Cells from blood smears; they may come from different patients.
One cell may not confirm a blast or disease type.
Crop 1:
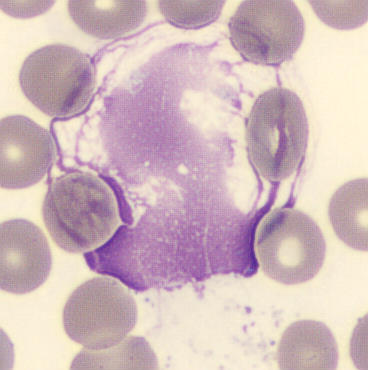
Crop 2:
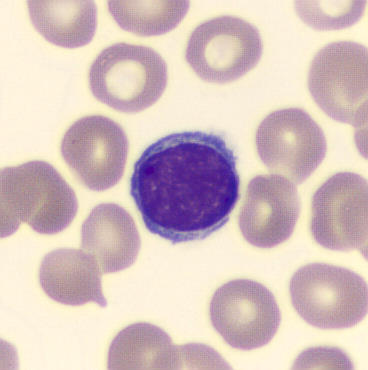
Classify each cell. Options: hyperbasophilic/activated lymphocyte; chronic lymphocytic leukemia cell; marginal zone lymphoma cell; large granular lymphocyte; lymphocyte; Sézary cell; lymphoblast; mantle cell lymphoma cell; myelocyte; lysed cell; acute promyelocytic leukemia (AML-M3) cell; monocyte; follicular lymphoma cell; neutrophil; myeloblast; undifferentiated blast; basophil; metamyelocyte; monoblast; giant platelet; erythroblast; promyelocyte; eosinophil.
Crop 1: lysed cell
Crop 2: marginal zone lymphoma cell